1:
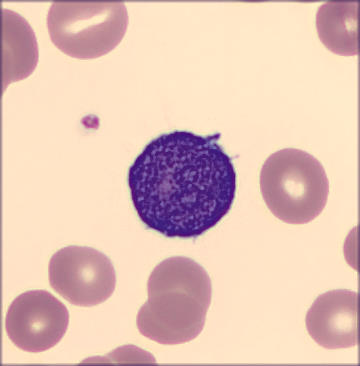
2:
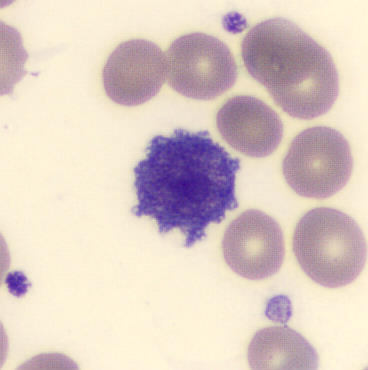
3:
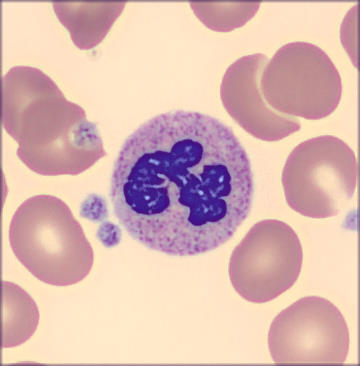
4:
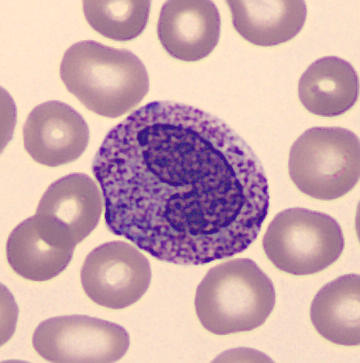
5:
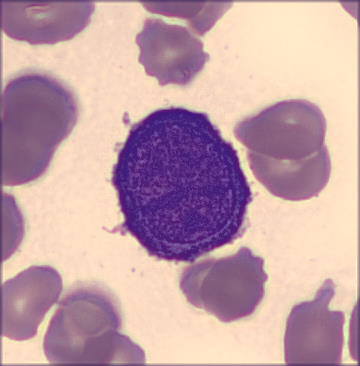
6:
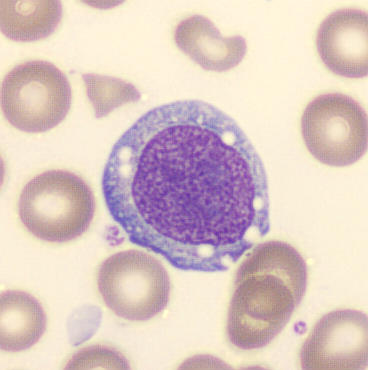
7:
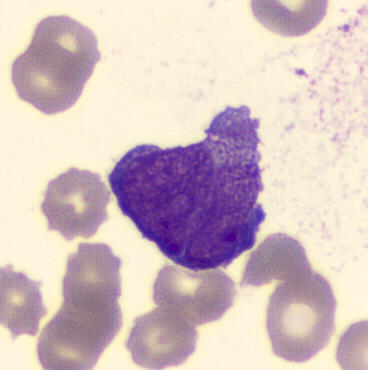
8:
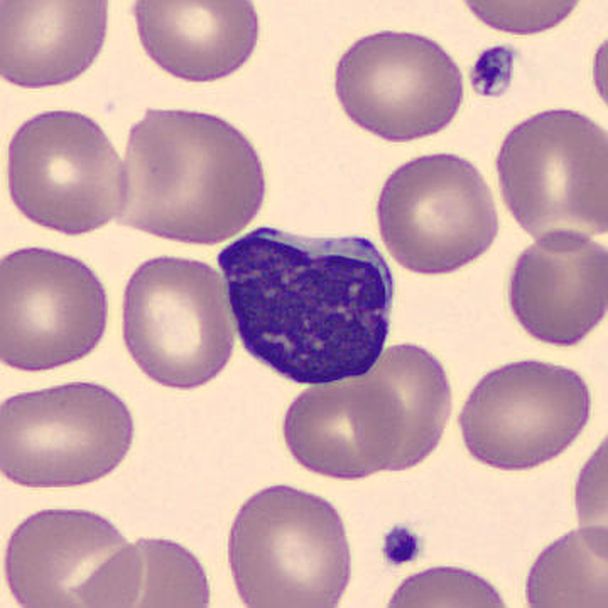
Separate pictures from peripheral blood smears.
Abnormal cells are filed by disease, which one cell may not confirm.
1: lymphoblast
2: giant platelet
3: neutrophil
4: metamyelocyte
5: acute promyelocytic leukemia (AML-M3) cell
6: monoblast
7: acute promyelocytic leukemia (AML-M3) cell
8: chronic lymphocytic leukemia cell